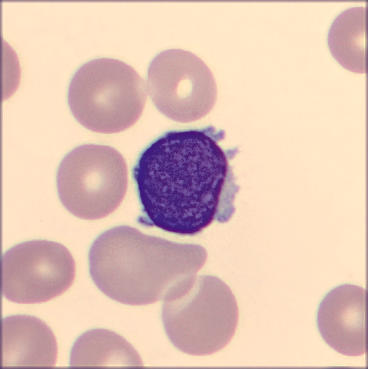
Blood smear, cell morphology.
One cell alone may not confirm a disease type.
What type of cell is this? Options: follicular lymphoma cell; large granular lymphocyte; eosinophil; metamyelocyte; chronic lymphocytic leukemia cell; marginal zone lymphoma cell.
This is a follicular lymphoma cell.